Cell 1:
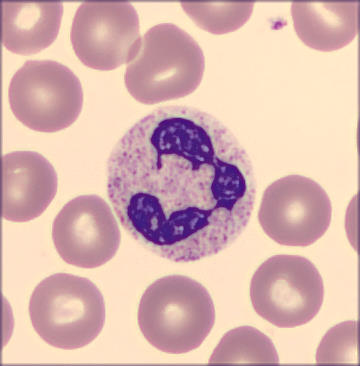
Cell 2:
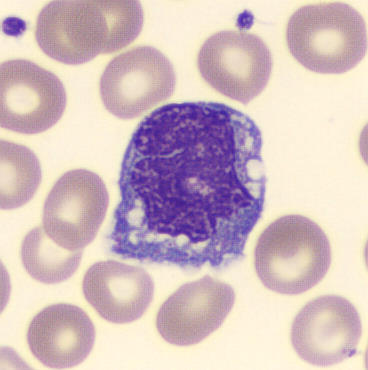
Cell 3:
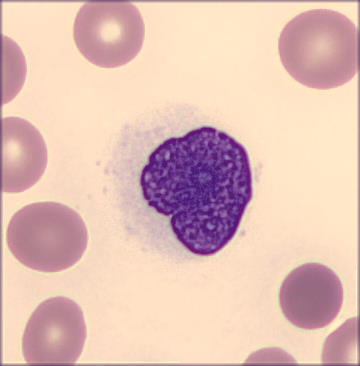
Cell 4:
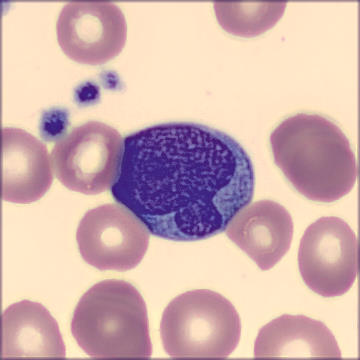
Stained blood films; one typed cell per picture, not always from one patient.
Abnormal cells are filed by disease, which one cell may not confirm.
Cell 1: neutrophil
Cell 2: monocyte
Cell 3: lysed cell
Cell 4: myeloblast